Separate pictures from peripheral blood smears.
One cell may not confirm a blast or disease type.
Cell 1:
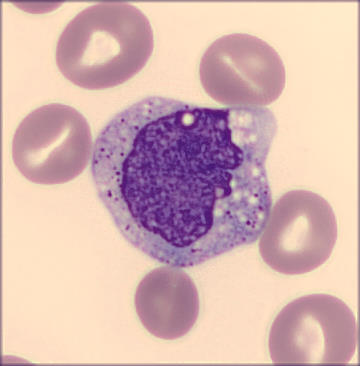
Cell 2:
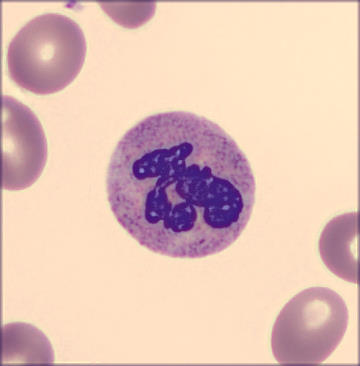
Cell 1: monocyte
Cell 2: neutrophil